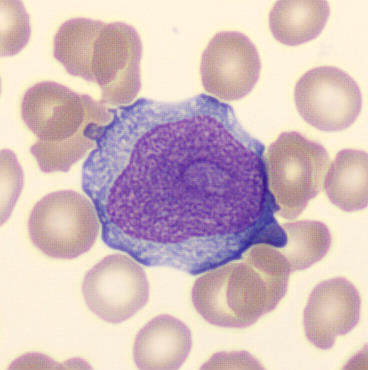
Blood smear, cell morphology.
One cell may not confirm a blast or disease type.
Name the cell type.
Monoblast.